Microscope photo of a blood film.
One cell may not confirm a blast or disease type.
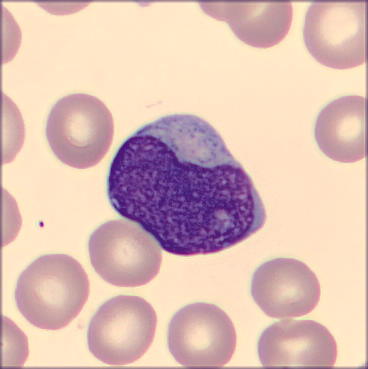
This is a lymphoblast.